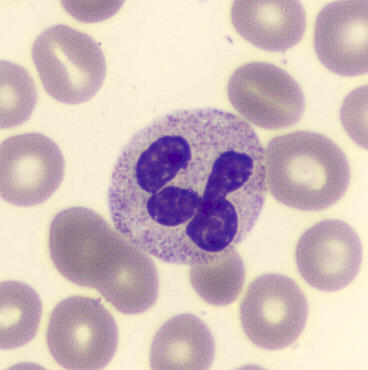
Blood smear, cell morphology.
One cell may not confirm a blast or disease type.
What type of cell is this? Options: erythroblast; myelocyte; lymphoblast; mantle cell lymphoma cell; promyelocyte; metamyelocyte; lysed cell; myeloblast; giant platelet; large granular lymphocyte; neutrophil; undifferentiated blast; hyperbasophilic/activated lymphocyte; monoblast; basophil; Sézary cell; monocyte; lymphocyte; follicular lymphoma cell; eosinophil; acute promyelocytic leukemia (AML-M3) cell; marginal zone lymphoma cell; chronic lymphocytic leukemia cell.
Neutrophil.